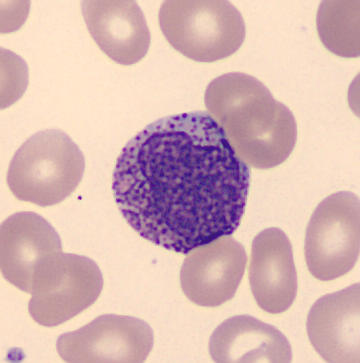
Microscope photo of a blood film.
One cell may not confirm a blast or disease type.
Cell type: myelocyte.